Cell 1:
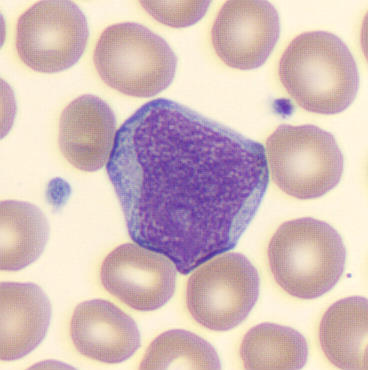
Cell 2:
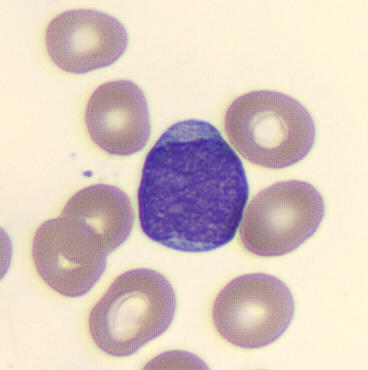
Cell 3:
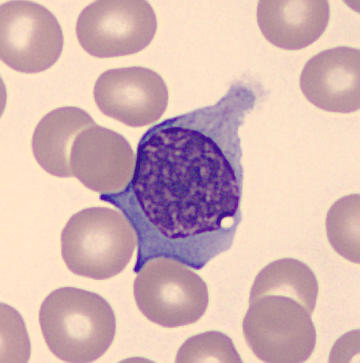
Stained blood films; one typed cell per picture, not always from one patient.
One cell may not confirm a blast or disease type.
Cell 1: mantle cell lymphoma cell
Cell 2: undifferentiated blast
Cell 3: hyperbasophilic/activated lymphocyte